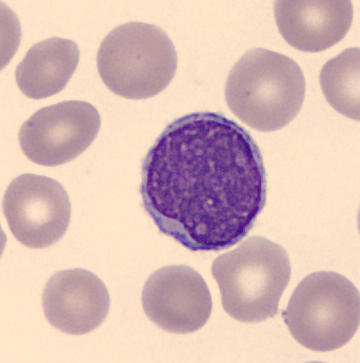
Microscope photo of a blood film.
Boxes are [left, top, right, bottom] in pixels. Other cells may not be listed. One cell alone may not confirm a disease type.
[139, 109, 268, 255]: mantle cell lymphoma cell